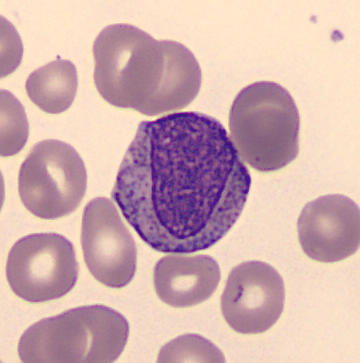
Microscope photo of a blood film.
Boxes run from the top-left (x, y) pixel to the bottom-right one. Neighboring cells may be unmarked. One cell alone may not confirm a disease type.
Myelocyte: (111, 110) to (252, 256)